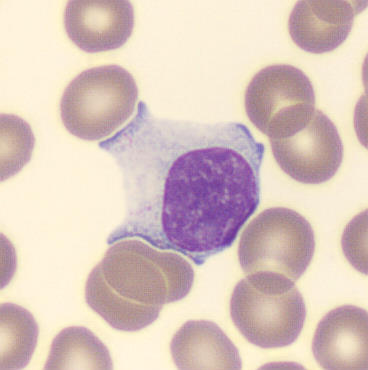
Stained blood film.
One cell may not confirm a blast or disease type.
The cell is a hyperbasophilic/activated lymphocyte.